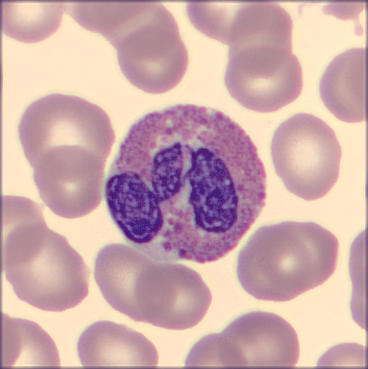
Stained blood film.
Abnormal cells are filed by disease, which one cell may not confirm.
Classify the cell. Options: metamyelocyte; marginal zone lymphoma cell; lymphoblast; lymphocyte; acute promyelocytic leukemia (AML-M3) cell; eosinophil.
Eosinophil.